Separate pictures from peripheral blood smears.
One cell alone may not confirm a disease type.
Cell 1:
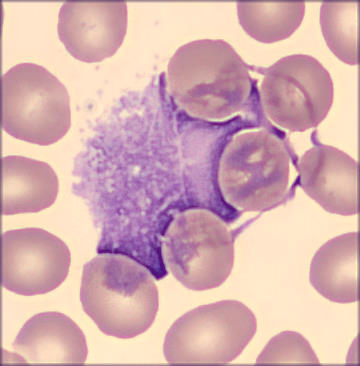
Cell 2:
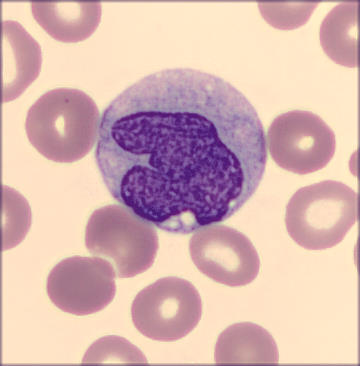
Cell 1: lysed cell
Cell 2: monocyte